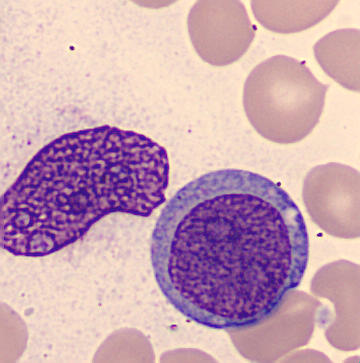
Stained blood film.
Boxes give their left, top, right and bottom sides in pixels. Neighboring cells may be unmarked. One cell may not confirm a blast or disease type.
Monoblast: left=149, top=168, right=309, bottom=329